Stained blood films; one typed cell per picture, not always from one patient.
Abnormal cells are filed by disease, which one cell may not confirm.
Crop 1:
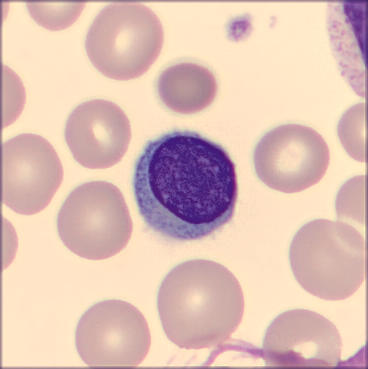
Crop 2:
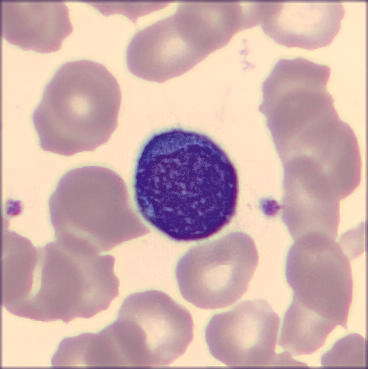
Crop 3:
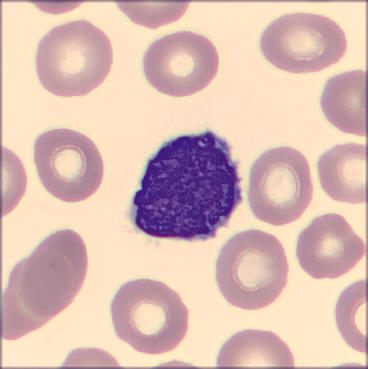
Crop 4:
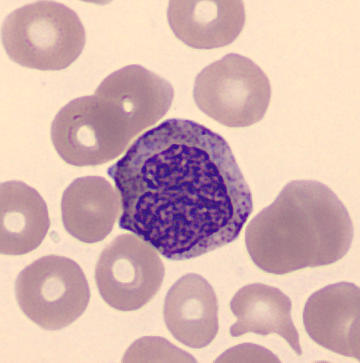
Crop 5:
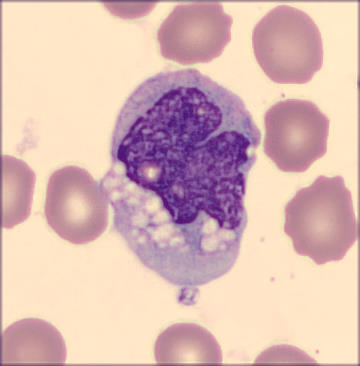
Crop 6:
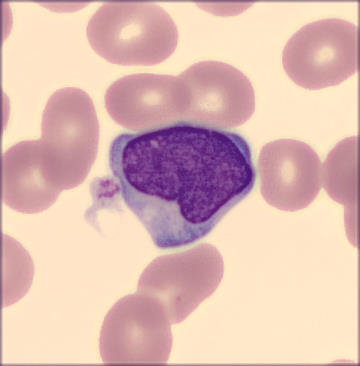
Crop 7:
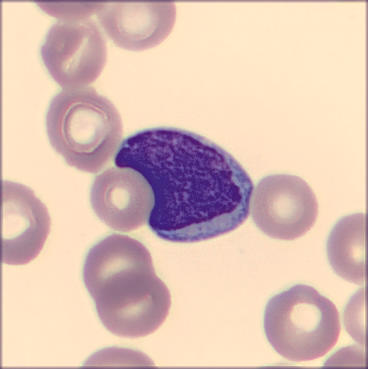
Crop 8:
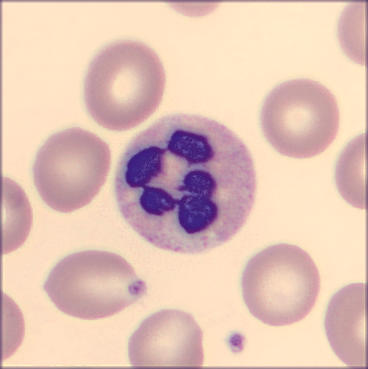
Crop 1: chronic lymphocytic leukemia cell
Crop 2: hyperbasophilic/activated lymphocyte
Crop 3: lymphoblast
Crop 4: metamyelocyte
Crop 5: monocyte
Crop 6: follicular lymphoma cell
Crop 7: undifferentiated blast
Crop 8: neutrophil